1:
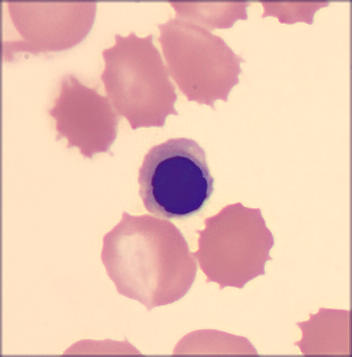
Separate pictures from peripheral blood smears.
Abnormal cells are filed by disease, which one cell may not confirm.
Erythroblast.
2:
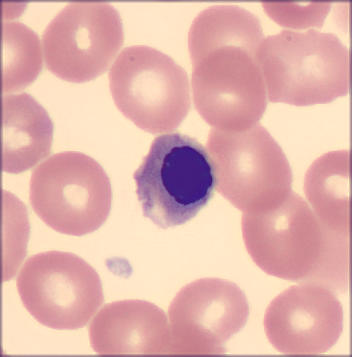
Erythroblast.
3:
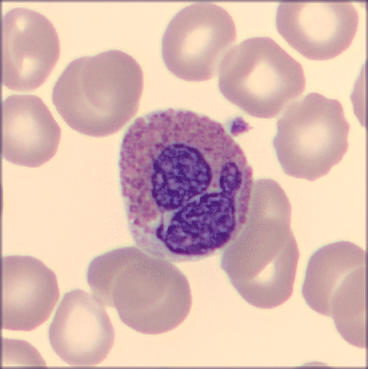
Eosinophil.
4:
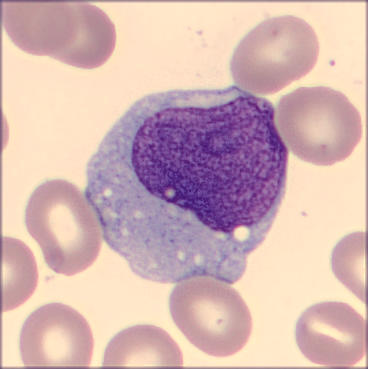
Monoblast.
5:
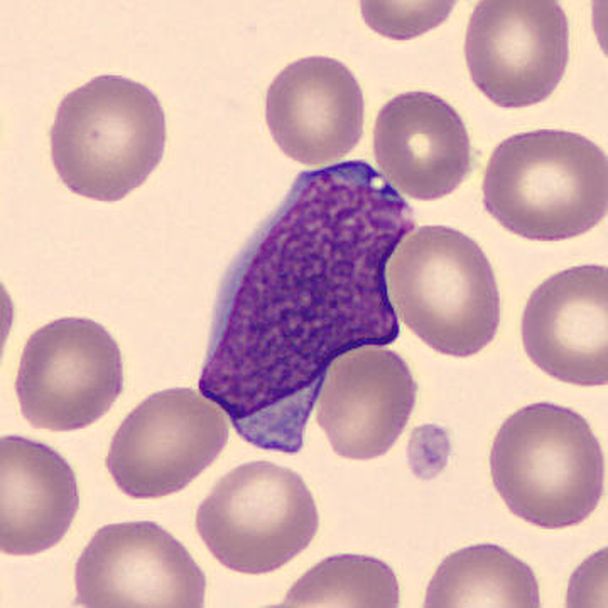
Undifferentiated blast.
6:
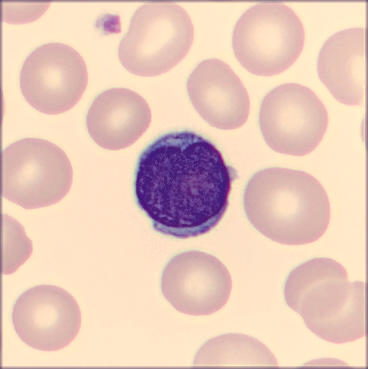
Sézary cell.